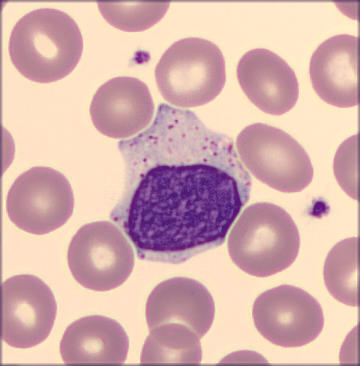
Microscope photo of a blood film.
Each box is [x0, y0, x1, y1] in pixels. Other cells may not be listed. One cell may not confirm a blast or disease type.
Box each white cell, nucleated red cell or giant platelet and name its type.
Large granular lymphocyte: [111, 106, 250, 266]